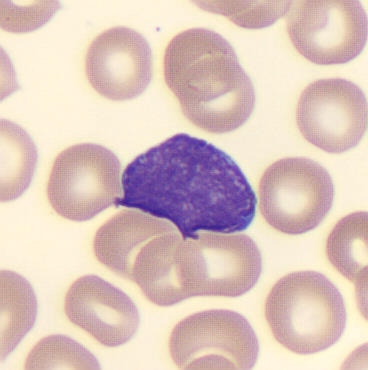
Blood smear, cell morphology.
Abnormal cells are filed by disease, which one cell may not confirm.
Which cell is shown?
This is a lymphoblast.